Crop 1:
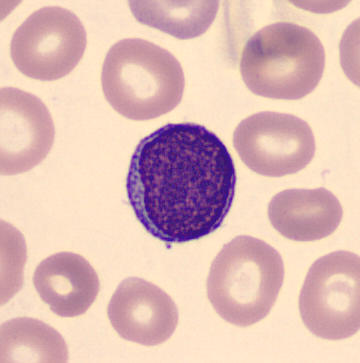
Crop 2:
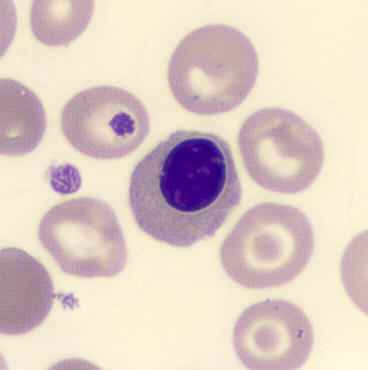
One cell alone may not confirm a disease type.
Separate pictures from peripheral blood smears.
Crop 1: marginal zone lymphoma cell
Crop 2: erythroblast